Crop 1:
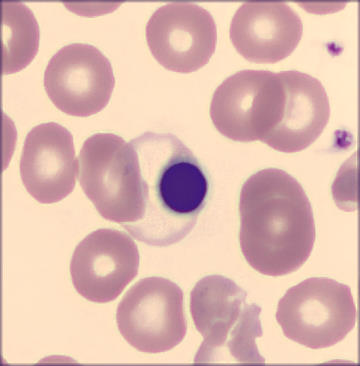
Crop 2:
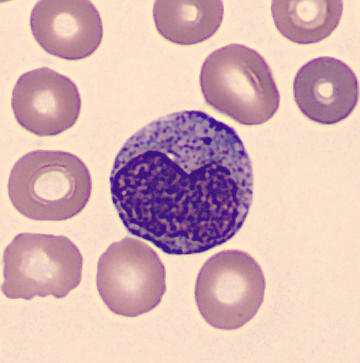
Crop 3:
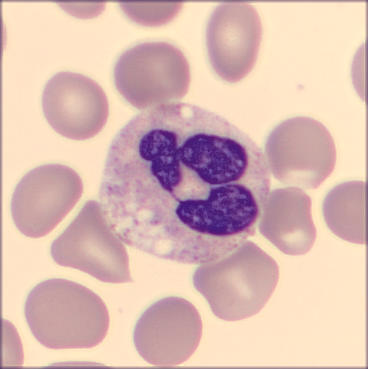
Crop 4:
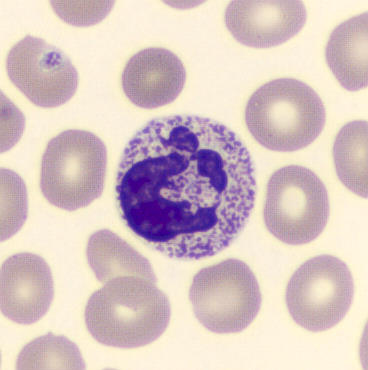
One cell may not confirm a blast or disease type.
Separate pictures from peripheral blood smears.
Crop 1: erythroblast
Crop 2: myelocyte
Crop 3: neutrophil
Crop 4: neutrophil